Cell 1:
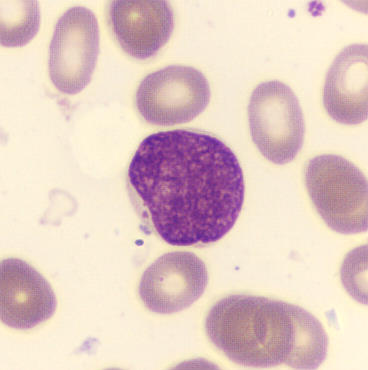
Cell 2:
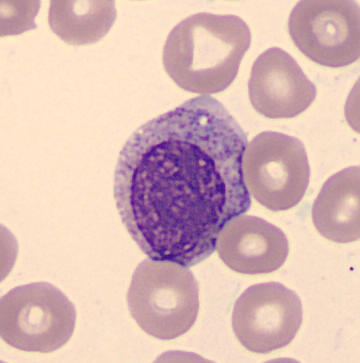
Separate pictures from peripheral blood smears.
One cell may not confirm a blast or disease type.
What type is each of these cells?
Cell 1: lymphoblast
Cell 2: myelocyte